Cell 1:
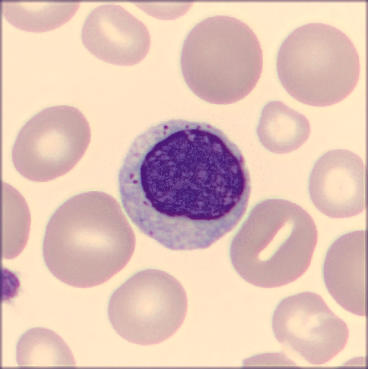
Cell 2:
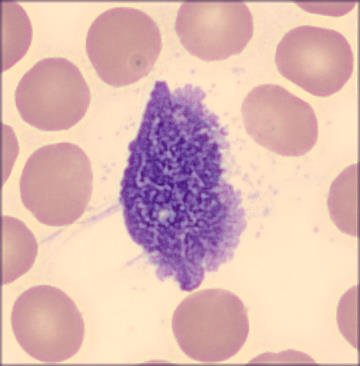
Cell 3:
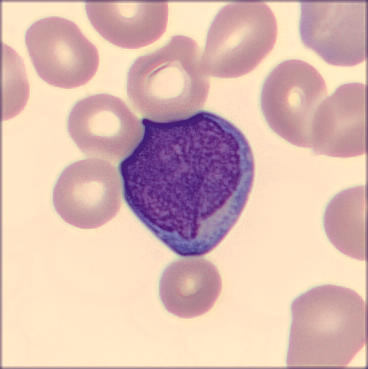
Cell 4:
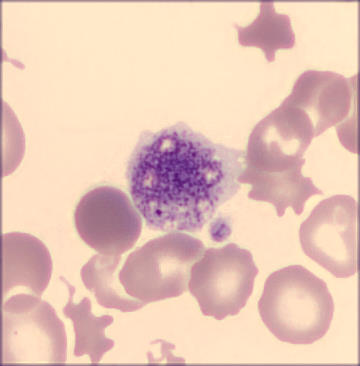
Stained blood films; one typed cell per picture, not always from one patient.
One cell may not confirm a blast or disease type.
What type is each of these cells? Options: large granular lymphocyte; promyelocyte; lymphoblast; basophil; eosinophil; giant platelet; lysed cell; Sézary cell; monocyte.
Cell 1: large granular lymphocyte
Cell 2: lysed cell
Cell 3: lymphoblast
Cell 4: giant platelet